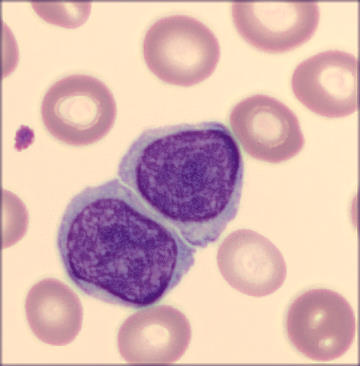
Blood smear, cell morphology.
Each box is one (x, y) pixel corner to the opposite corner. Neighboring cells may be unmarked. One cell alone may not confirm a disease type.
(54, 179) to (193, 310): chronic lymphocytic leukemia cell
(120, 119) to (244, 247): chronic lymphocytic leukemia cell